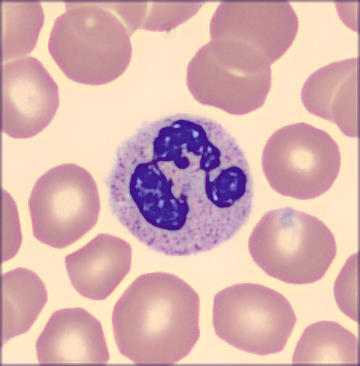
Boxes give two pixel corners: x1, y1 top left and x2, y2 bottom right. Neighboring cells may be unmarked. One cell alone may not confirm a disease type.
Stained blood film.
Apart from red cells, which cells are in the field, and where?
Neutrophil: x1=106 y1=113 x2=254 y2=259